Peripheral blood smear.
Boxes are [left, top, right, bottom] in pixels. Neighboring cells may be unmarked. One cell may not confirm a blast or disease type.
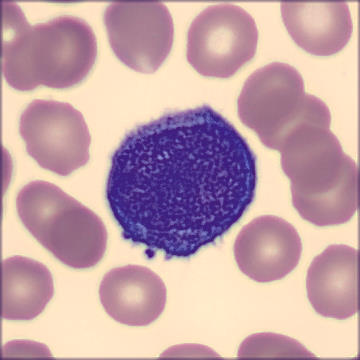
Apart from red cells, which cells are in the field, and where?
Acute promyelocytic leukemia (AML-M3) cell: [104, 104, 259, 260]